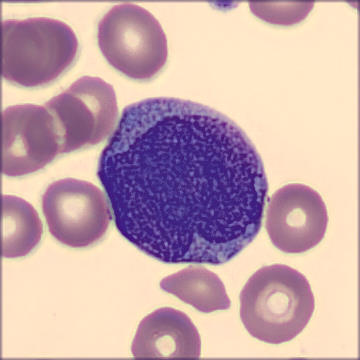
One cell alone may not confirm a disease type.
Stained blood film.
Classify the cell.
The cell is an acute promyelocytic leukemia (AML-M3) cell.